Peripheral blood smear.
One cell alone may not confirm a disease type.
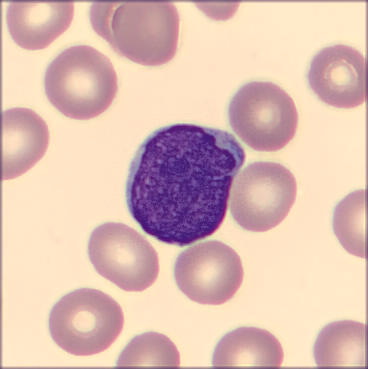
Lymphoblast.